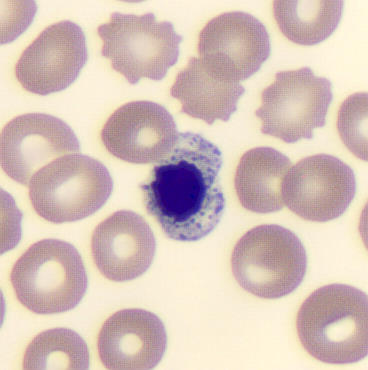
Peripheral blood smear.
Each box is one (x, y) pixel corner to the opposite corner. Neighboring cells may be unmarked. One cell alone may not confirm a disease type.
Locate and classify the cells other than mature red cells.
Erythroblast: (144, 129) to (227, 243)